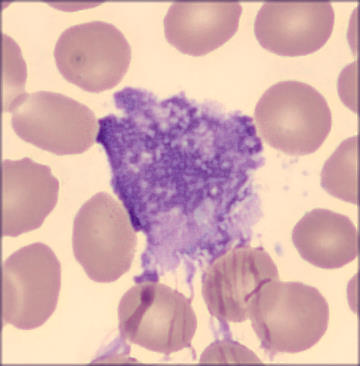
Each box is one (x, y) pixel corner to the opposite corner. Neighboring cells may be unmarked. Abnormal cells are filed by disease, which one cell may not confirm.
Microscope photo of a blood film.
(95, 85) to (266, 273): lysed cell